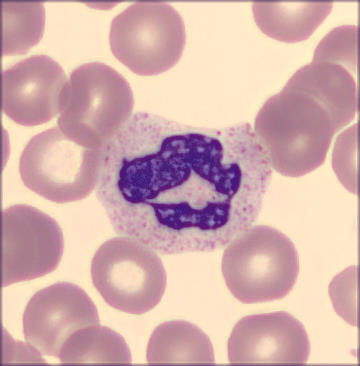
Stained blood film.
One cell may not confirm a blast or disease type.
Classified as a neutrophil.